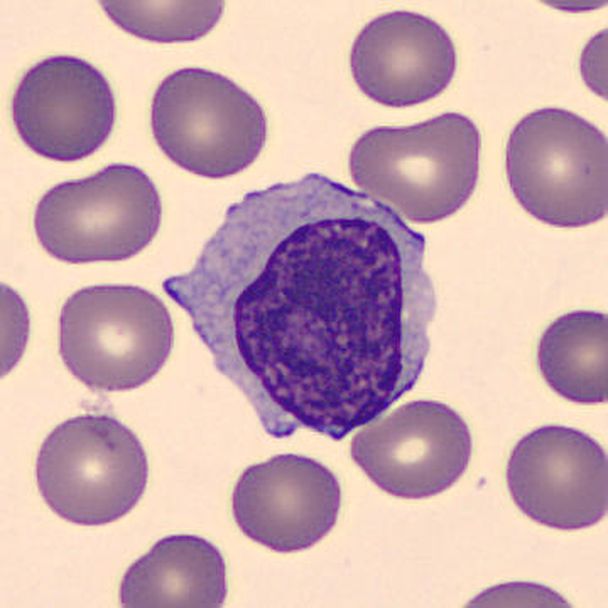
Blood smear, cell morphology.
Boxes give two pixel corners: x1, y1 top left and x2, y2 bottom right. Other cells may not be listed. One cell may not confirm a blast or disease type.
x1=168 y1=172 x2=436 y2=441: marginal zone lymphoma cell